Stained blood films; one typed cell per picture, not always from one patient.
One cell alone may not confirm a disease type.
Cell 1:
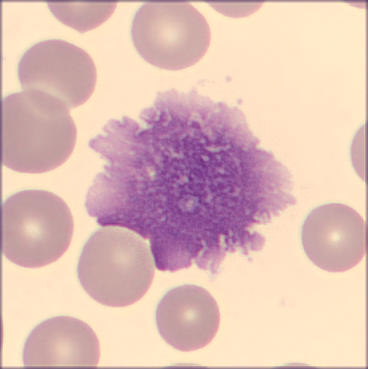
Lysed cell.
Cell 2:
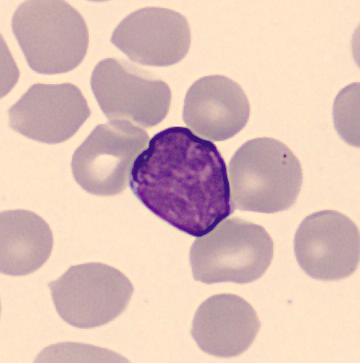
Follicular lymphoma cell.